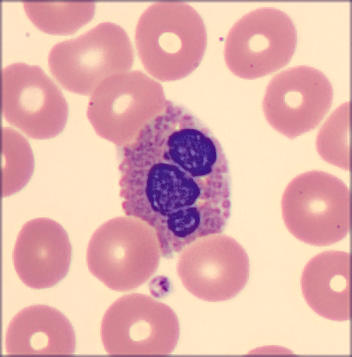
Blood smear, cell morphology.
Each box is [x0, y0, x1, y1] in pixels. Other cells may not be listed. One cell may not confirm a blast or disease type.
Eosinophil: [116, 100, 233, 258]